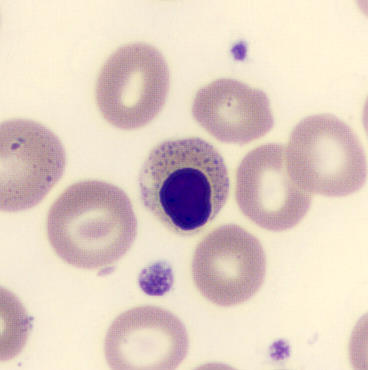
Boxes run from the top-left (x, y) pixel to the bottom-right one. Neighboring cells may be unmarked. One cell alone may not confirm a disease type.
Microscope photo of a blood film.
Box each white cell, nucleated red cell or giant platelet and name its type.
Erythroblast: (137, 135) to (230, 234)